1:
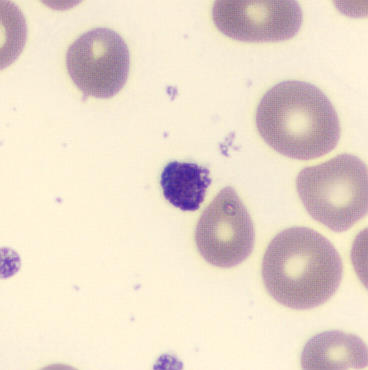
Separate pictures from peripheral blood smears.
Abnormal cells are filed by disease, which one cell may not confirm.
Giant platelet.
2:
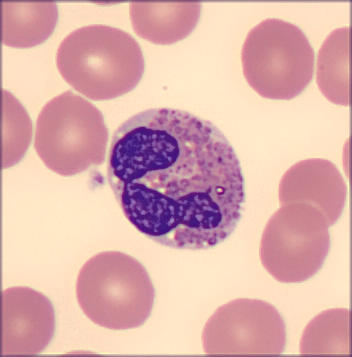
Eosinophil.
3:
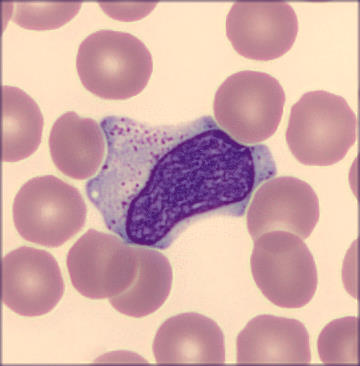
Large granular lymphocyte.
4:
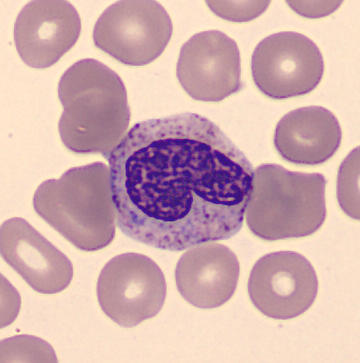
Metamyelocyte.
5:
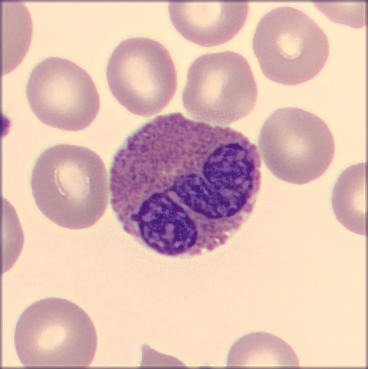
Eosinophil.
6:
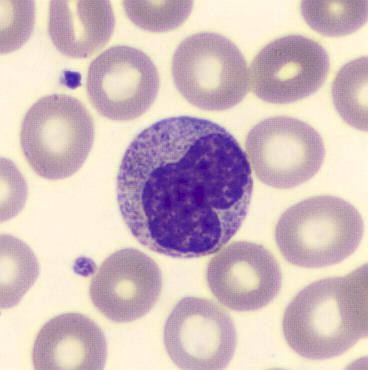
Metamyelocyte.
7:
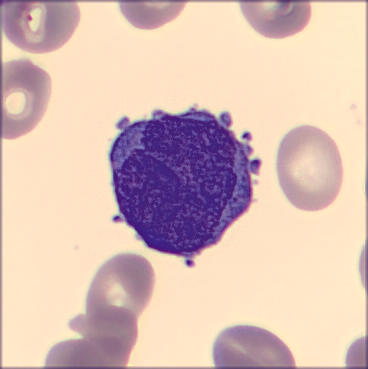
Acute promyelocytic leukemia (AML-M3) cell.
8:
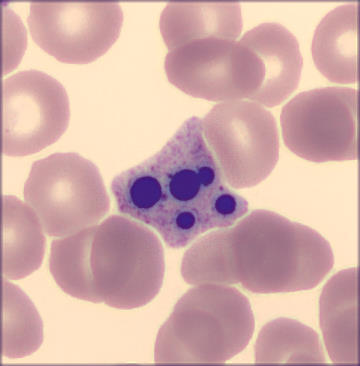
Neutrophil.